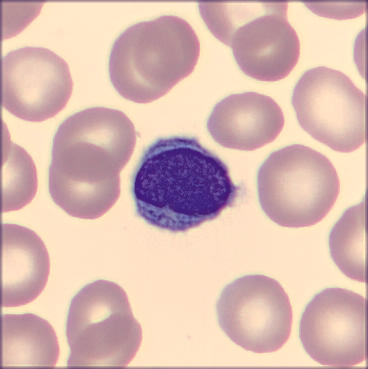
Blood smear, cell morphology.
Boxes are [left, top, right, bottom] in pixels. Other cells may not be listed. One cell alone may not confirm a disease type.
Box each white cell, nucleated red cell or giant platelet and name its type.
Lymphocyte: [130, 133, 236, 233]